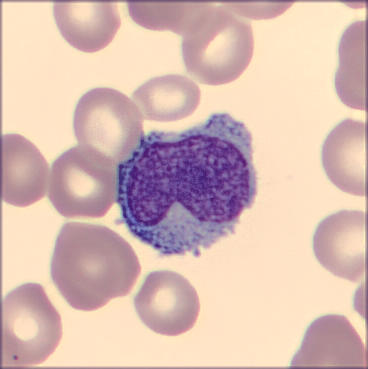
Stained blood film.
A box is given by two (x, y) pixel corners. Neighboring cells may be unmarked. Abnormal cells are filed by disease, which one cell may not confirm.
Hyperbasophilic/activated lymphocyte: (115, 112)-(258, 260)
Hyperbasophilic/activated lymphocyte: (326, 1)-(364, 10)